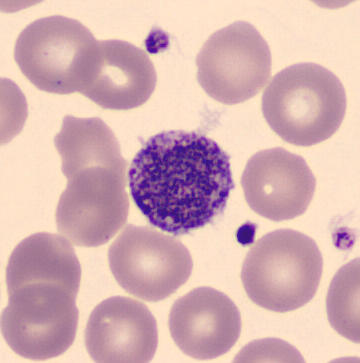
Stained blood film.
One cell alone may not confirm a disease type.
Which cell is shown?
The cell is a giant platelet.